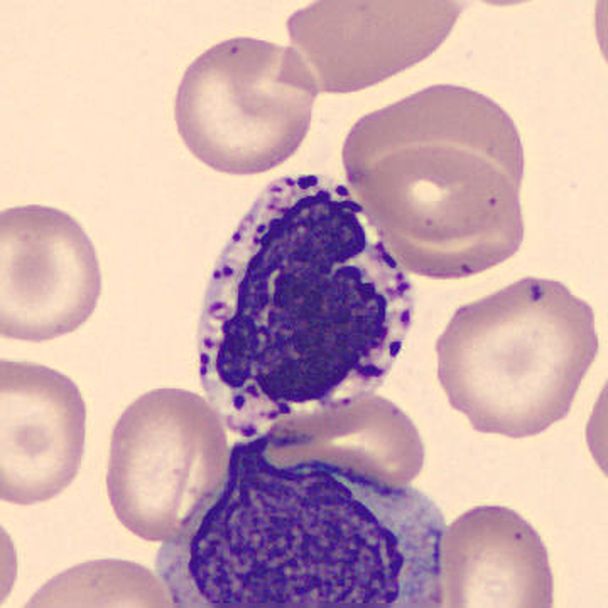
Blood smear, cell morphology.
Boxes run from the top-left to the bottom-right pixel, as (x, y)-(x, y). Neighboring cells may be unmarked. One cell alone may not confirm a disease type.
Basophil: (198, 171)-(414, 415)